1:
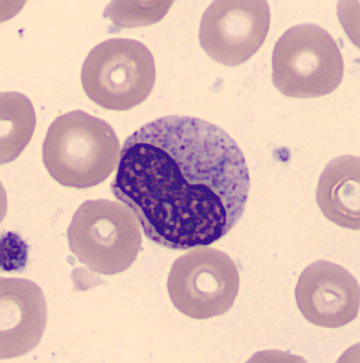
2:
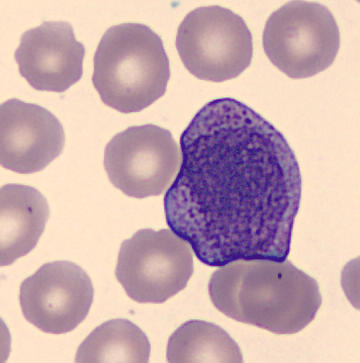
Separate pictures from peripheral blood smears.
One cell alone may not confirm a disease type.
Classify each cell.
1: metamyelocyte
2: acute promyelocytic leukemia (AML-M3) cell